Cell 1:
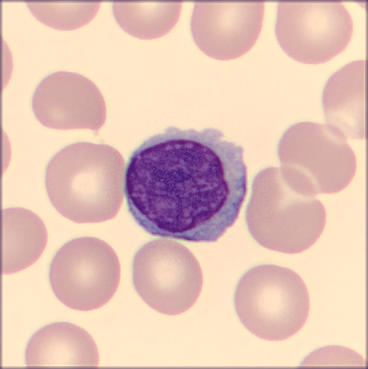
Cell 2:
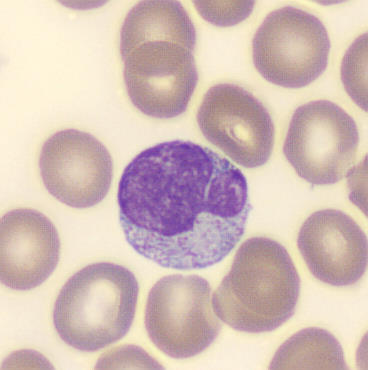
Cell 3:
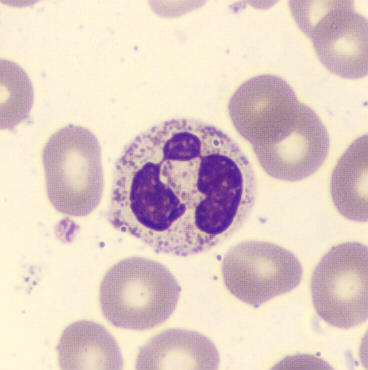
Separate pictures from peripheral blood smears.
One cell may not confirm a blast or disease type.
Cell 1: lymphocyte
Cell 2: large granular lymphocyte
Cell 3: neutrophil